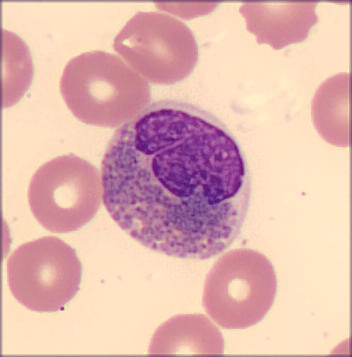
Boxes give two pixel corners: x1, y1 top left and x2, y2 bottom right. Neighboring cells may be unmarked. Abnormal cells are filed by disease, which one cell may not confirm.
Stained blood film.
Eosinophil: x1=98 y1=99 x2=251 y2=261